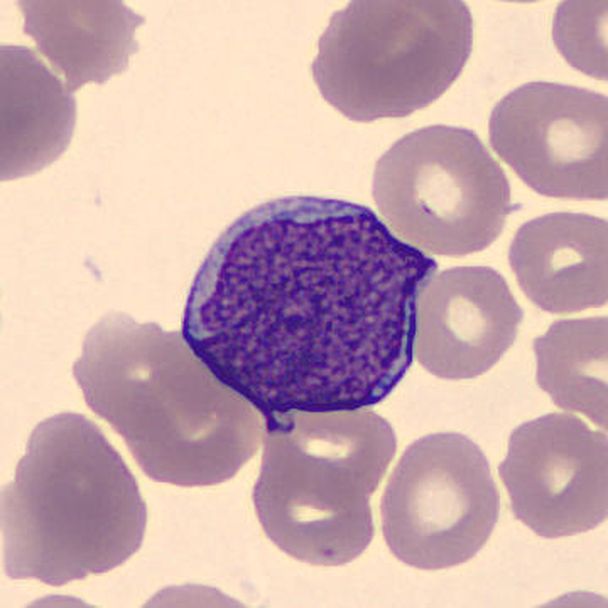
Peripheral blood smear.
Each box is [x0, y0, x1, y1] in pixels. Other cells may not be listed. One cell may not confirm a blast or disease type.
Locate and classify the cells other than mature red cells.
Myeloblast: [179, 193, 438, 420]